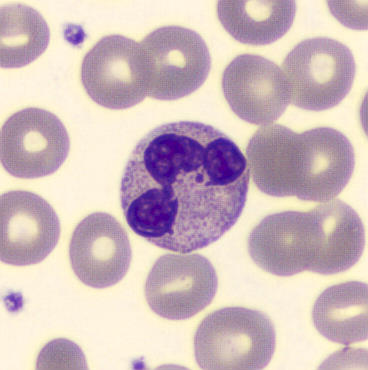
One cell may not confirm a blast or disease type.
Stained blood film.
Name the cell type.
Neutrophil.